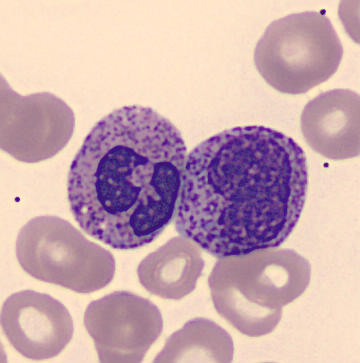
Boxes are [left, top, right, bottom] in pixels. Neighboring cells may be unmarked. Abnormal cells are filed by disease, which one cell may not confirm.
Stained blood film.
[176, 122, 309, 256]: metamyelocyte